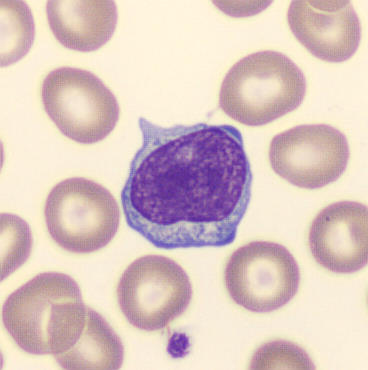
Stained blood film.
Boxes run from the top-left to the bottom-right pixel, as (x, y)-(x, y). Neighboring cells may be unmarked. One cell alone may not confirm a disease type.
Hyperbasophilic/activated lymphocyte: (117, 116)-(258, 252)